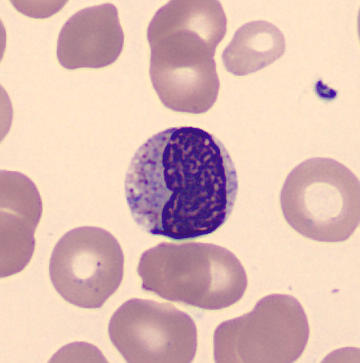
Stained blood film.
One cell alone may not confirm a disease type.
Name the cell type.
This is a metamyelocyte.